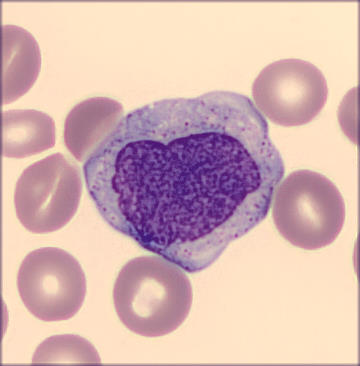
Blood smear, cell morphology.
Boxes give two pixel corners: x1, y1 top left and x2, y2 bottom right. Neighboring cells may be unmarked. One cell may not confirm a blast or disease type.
x1=82 y1=88 x2=284 y2=274: monocyte